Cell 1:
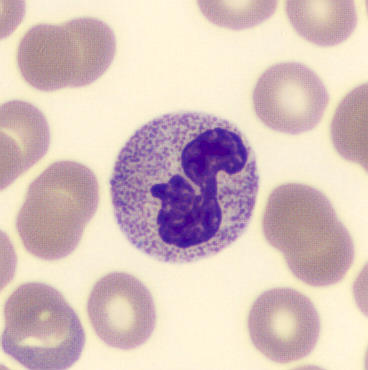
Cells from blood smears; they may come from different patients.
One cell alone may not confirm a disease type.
Neutrophil.
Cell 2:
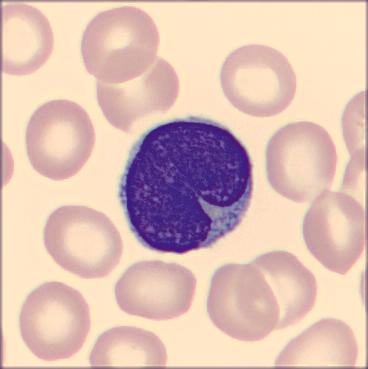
Sézary cell.